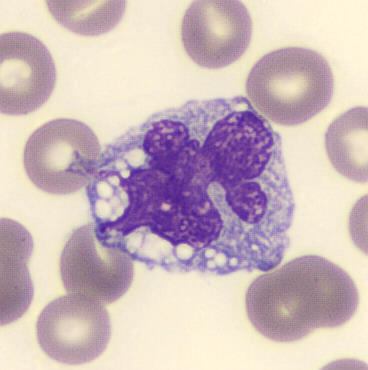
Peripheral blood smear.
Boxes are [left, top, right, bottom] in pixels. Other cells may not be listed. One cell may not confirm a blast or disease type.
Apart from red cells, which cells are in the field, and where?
Monocyte: [87, 92, 296, 280]